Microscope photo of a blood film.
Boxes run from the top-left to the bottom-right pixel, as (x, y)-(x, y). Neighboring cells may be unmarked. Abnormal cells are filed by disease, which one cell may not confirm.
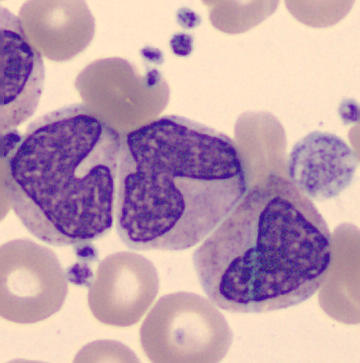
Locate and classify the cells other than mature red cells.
Metamyelocyte: (3, 103)-(120, 247)
Metamyelocyte: (113, 114)-(248, 252)
Metamyelocyte: (194, 174)-(331, 316)
3 cells are marked: metamyelocyte (3).